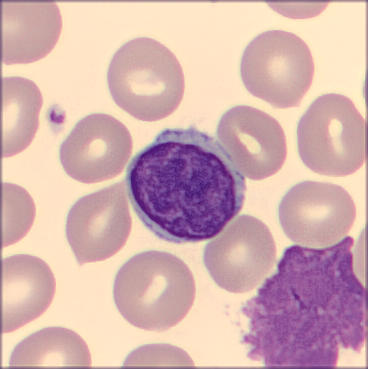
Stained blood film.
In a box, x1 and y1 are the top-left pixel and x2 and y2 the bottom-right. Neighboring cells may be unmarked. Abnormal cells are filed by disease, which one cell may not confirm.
x1=126 y1=125 x2=245 y2=244: chronic lymphocytic leukemia cell
x1=243 y1=220 x2=342 y2=369: lysed cell